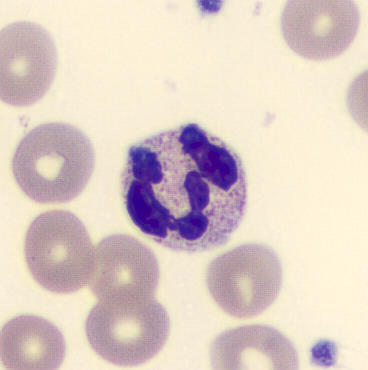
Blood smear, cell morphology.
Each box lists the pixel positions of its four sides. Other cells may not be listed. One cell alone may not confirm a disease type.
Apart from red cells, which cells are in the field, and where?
Neutrophil: left=118, top=119, right=250, bottom=256